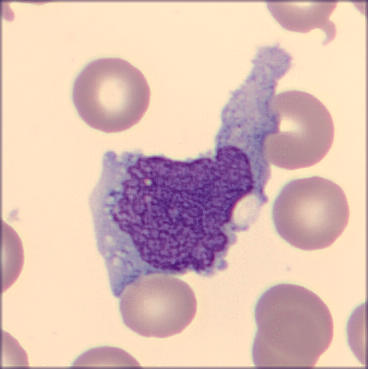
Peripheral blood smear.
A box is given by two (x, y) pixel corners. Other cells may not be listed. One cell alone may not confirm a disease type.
Monocyte: (87, 144)-(266, 290)